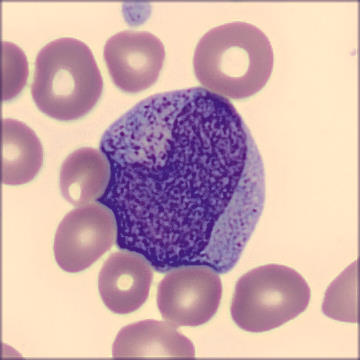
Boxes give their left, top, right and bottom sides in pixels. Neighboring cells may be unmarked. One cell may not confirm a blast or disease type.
Stained blood film.
Acute promyelocytic leukemia (AML-M3) cell: left=94, top=87, right=265, bottom=276